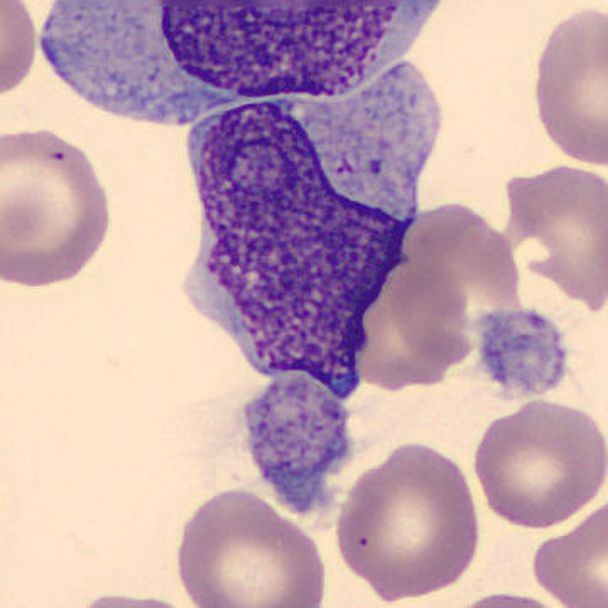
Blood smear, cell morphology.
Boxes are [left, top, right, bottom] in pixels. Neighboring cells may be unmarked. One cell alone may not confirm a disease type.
Myeloblast: [187, 83, 438, 445]